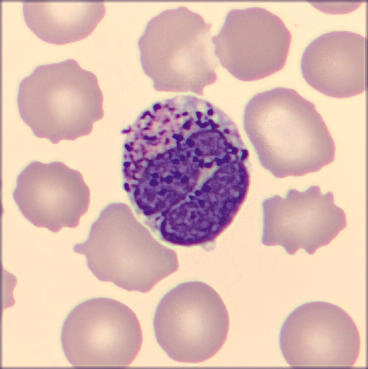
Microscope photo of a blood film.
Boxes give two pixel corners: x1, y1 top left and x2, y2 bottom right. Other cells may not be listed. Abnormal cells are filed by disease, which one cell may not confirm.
x1=118 y1=94 x2=252 y2=249: basophil